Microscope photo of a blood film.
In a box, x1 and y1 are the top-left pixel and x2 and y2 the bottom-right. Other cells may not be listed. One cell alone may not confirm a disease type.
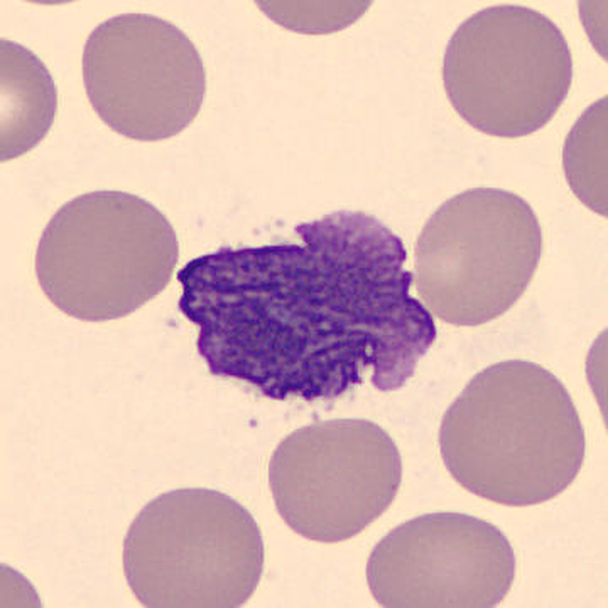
Lysed cell: x1=175 y1=207 x2=436 y2=411